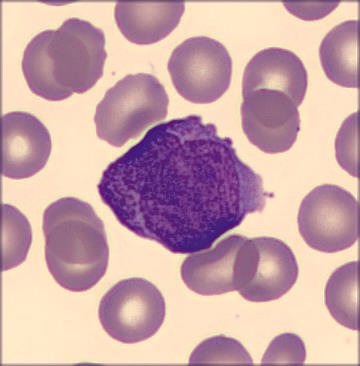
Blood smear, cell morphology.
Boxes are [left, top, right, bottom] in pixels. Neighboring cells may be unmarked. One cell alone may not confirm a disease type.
[96, 115, 263, 256]: acute promyelocytic leukemia (AML-M3) cell